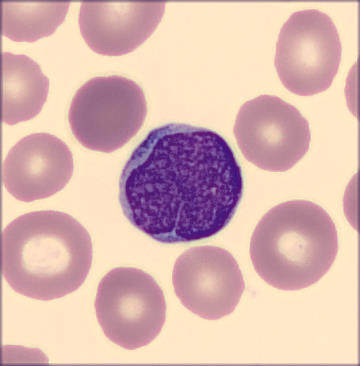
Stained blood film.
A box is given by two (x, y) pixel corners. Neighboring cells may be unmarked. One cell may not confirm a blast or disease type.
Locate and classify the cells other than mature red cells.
Follicular lymphoma cell: (117, 121)-(245, 245)